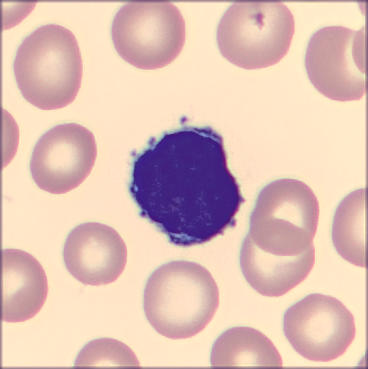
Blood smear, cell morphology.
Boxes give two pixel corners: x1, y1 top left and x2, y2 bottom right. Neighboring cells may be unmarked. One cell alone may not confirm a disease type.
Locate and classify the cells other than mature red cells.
Sézary cell: x1=127 y1=123 x2=242 y2=247